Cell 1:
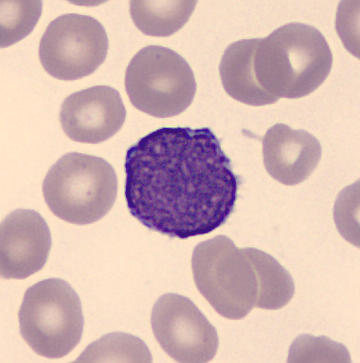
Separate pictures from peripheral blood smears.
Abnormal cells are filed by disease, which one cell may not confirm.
Mantle cell lymphoma cell.
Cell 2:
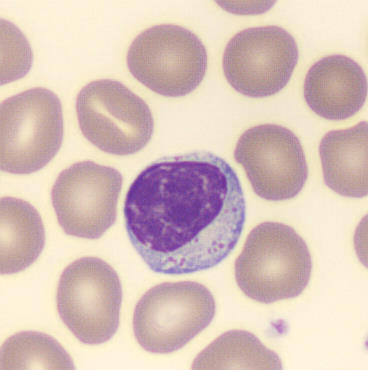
Large granular lymphocyte.